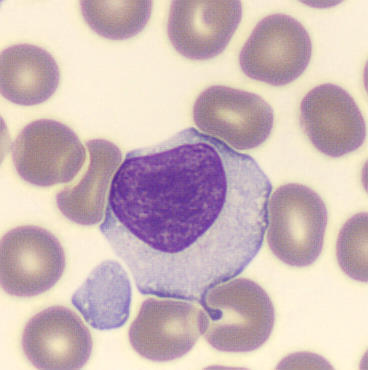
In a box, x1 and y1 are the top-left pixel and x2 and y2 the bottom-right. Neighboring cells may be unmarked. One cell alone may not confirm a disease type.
Microscope photo of a blood film.
Hyperbasophilic/activated lymphocyte: x1=98 y1=126 x2=275 y2=301